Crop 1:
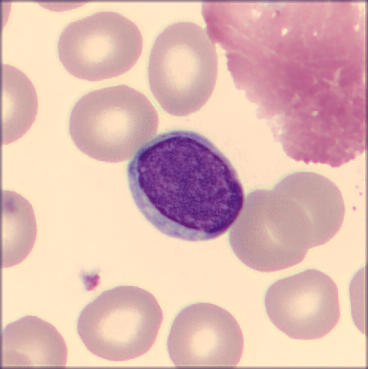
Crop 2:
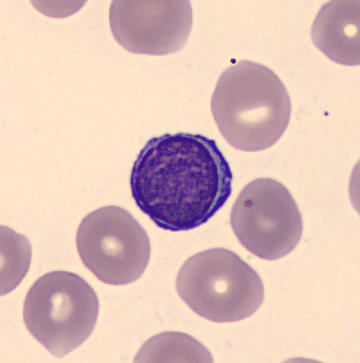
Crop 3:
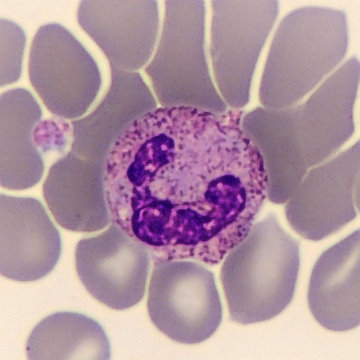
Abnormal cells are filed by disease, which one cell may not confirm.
Stained blood films; one typed cell per picture, not always from one patient.
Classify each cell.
Crop 1: lymphocyte
Crop 2: chronic lymphocytic leukemia cell
Crop 3: neutrophil